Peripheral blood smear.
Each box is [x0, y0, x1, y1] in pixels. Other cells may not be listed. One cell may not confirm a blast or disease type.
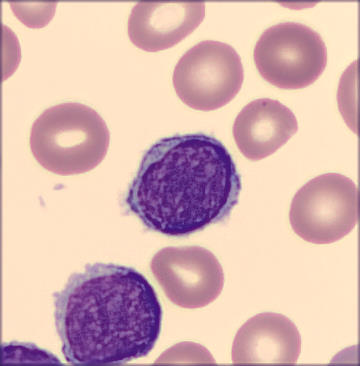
[52, 260, 163, 365]: chronic lymphocytic leukemia cell
[123, 131, 241, 238]: chronic lymphocytic leukemia cell